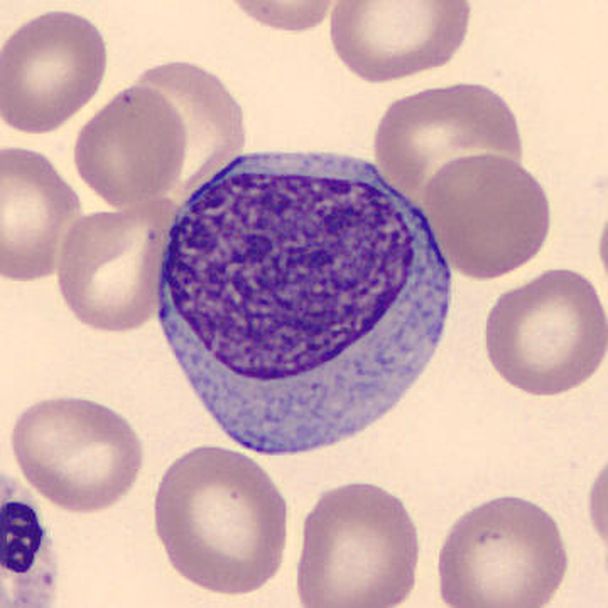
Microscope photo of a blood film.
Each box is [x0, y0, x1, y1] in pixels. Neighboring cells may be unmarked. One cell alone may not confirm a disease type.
Myeloblast: [154, 142, 453, 456]